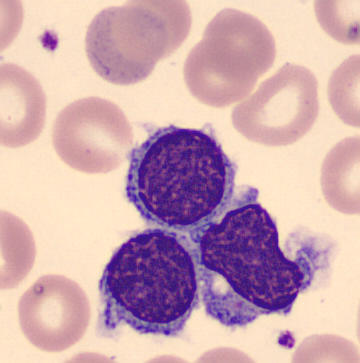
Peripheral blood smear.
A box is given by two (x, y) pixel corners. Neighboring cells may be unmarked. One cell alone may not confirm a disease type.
(97, 228)-(200, 337): marginal zone lymphoma cell
(123, 121)-(237, 231): marginal zone lymphoma cell
(193, 187)-(315, 328): marginal zone lymphoma cell
3 cells are marked: marginal zone lymphoma cell (3).